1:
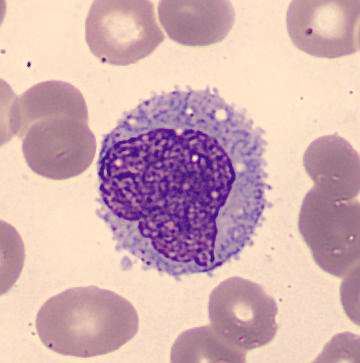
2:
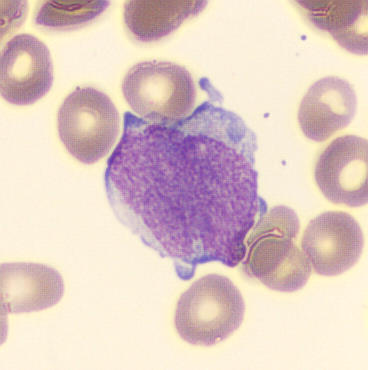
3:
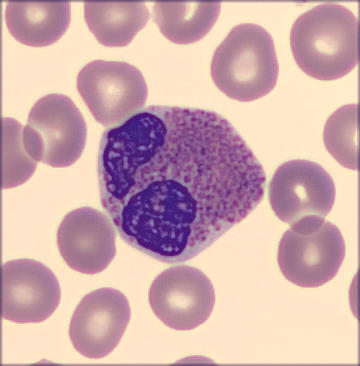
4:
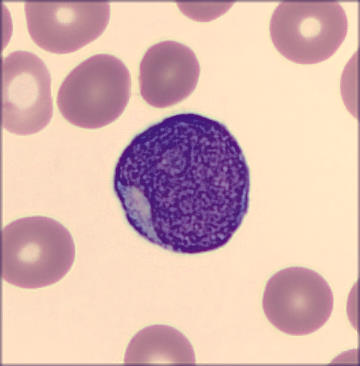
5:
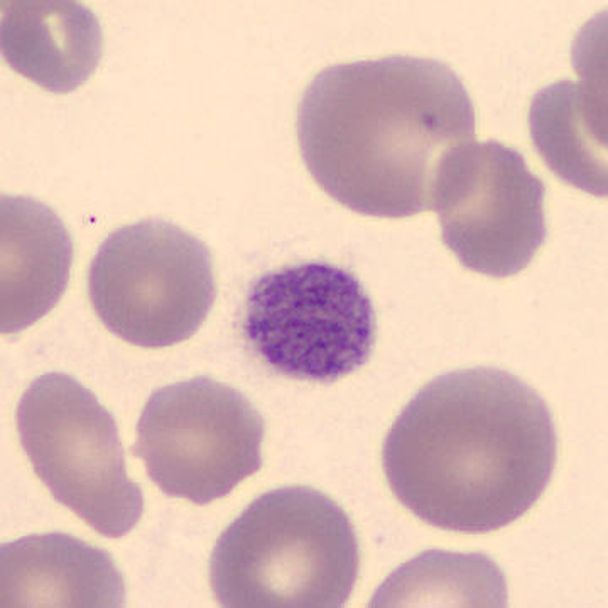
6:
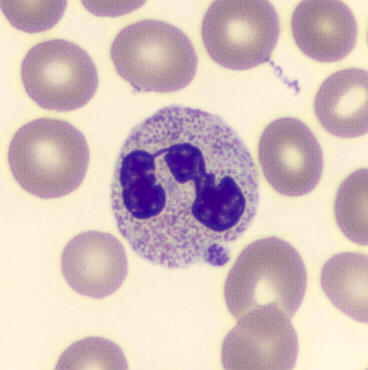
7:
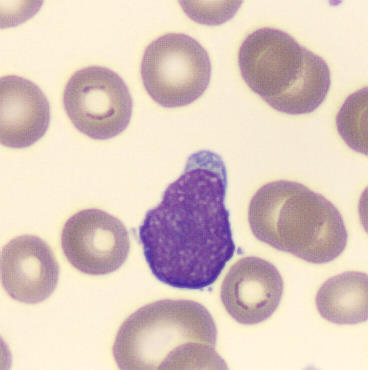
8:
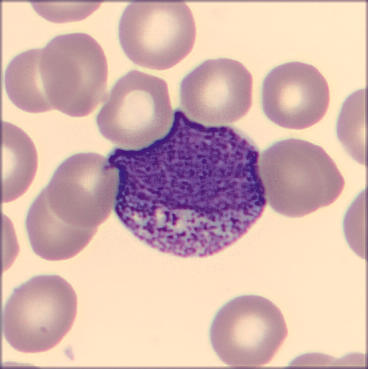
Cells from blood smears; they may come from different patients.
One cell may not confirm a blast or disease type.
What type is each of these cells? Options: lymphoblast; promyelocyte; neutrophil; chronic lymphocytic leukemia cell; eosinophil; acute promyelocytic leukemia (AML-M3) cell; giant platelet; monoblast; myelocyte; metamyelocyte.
1: monoblast
2: acute promyelocytic leukemia (AML-M3) cell
3: eosinophil
4: lymphoblast
5: giant platelet
6: neutrophil
7: lymphoblast
8: myelocyte